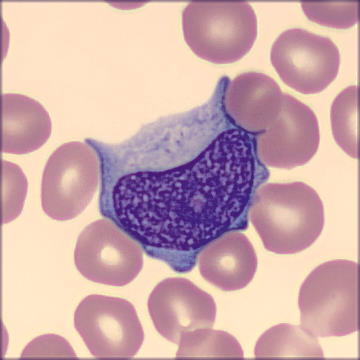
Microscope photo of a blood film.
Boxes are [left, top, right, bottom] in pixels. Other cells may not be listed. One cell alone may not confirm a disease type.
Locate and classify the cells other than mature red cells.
Hyperbasophilic/activated lymphocyte: [97, 94, 269, 272]